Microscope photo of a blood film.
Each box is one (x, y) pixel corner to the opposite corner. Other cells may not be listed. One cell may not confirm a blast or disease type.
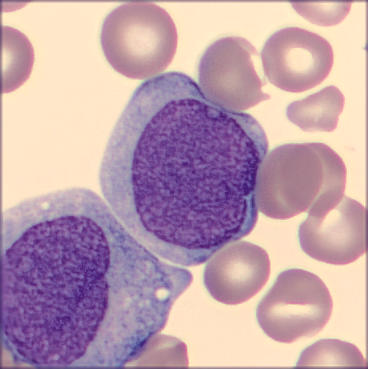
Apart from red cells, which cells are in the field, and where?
Monoblast: (0, 179) to (183, 369)
Monoblast: (97, 69) to (267, 267)